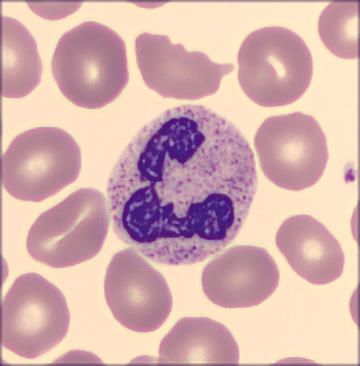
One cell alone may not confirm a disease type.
Peripheral blood smear.
The cell is a neutrophil.